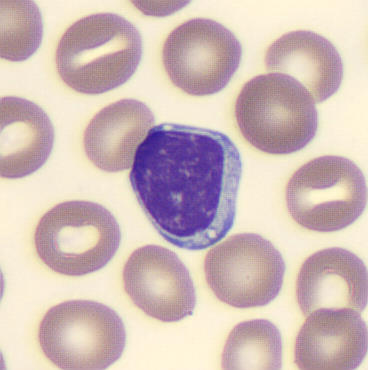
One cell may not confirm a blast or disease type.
Microscope photo of a blood film.
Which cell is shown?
The cell is a chronic lymphocytic leukemia cell.